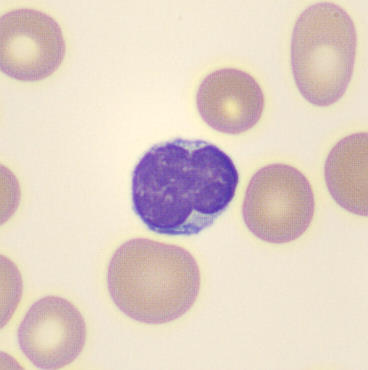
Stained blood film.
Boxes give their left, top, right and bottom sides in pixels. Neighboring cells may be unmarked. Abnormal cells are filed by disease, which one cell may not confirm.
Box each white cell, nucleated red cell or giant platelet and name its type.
Lymphocyte: left=129, top=134, right=240, bottom=239